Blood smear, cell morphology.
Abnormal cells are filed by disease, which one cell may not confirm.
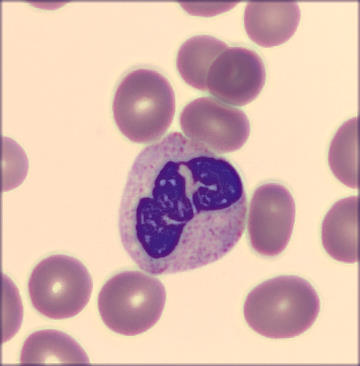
Classified as a neutrophil.